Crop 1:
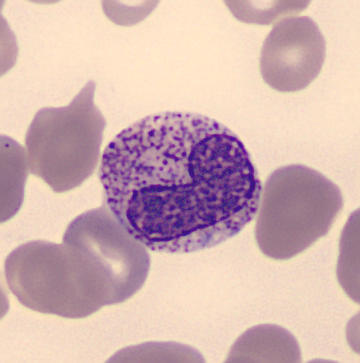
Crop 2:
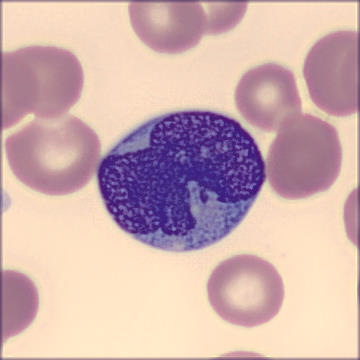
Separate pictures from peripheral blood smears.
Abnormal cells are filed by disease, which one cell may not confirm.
Crop 1: metamyelocyte
Crop 2: myeloblast